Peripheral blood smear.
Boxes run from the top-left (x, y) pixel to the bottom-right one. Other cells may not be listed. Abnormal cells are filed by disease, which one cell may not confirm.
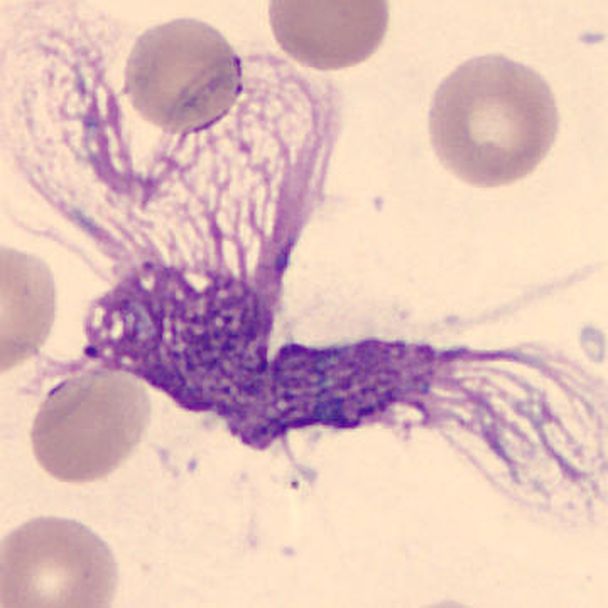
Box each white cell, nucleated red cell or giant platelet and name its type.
Lysed cell: (55, 73) to (439, 497)